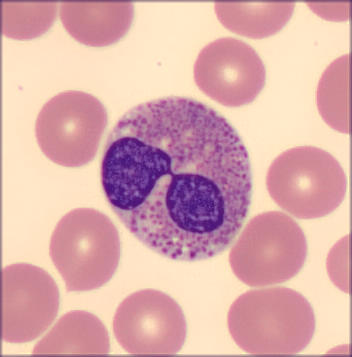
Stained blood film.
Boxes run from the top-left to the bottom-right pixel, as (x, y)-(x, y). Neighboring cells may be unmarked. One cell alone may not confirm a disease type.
(99, 95)-(254, 264): eosinophil